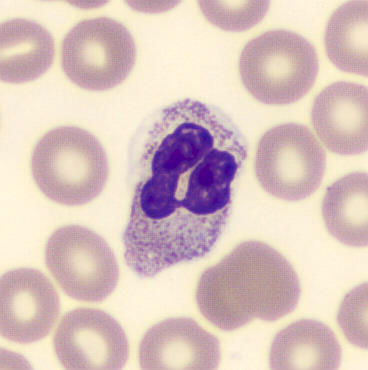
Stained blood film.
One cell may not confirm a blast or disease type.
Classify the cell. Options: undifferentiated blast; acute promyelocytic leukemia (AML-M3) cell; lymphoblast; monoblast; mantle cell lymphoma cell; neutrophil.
Neutrophil.